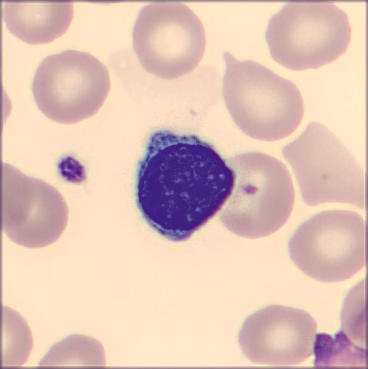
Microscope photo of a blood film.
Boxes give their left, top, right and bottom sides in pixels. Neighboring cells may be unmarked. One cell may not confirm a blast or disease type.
Chronic lymphocytic leukemia cell: left=134, top=127, right=233, bottom=241
Chronic lymphocytic leukemia cell: left=310, top=330, right=364, bottom=367